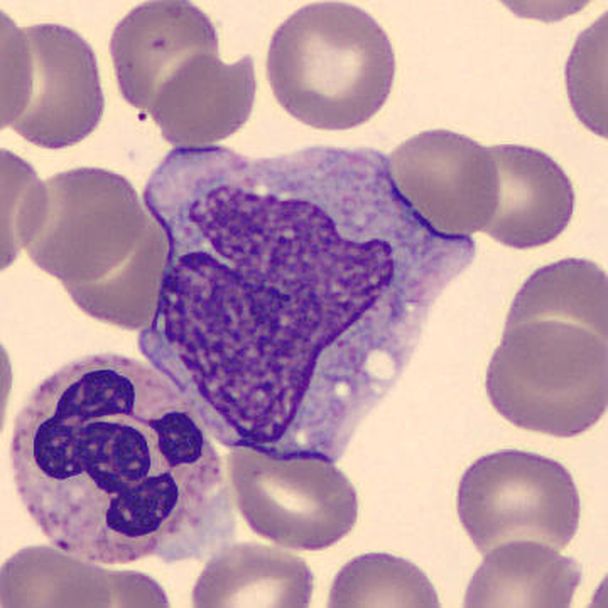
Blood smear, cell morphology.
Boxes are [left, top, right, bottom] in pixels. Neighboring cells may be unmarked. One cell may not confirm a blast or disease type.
Neutrophil: [9, 348, 234, 570]
Monocyte: [139, 145, 469, 466]